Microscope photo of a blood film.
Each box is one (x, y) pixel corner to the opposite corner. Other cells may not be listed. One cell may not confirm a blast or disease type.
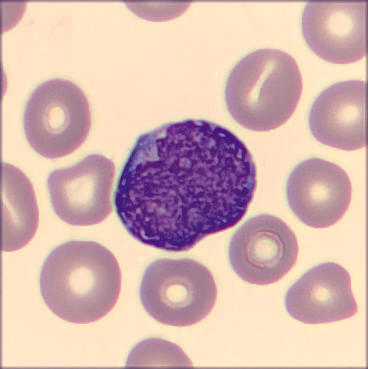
(112, 117) to (258, 253): lymphoblast